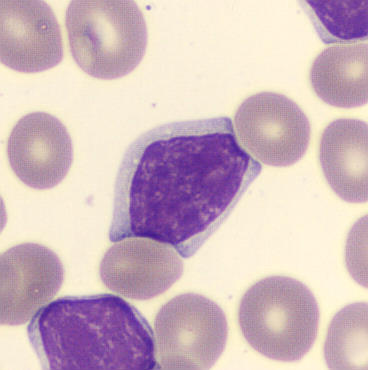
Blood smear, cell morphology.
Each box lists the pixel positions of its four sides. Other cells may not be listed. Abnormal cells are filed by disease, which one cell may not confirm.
Chronic lymphocytic leukemia cell: left=108, top=115, right=262, bottom=260